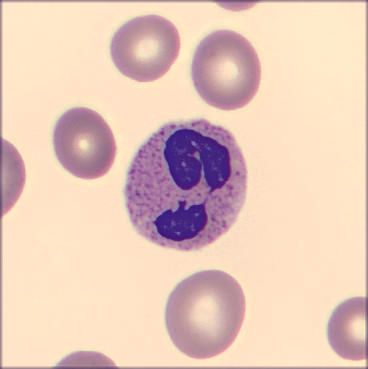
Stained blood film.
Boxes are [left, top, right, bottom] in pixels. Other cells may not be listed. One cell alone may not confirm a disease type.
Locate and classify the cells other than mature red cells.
Neutrophil: [122, 116, 248, 251]